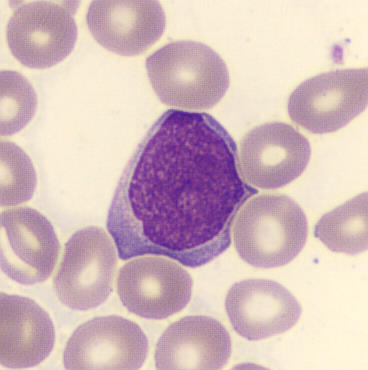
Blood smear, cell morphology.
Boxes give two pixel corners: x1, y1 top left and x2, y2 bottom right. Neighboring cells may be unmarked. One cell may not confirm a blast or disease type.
x1=103 y1=104 x2=247 y2=271: myeloblast